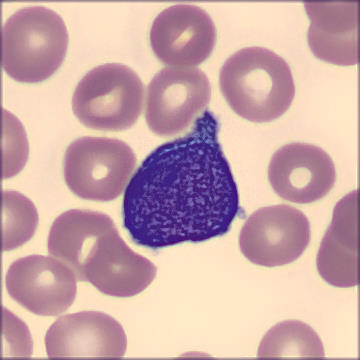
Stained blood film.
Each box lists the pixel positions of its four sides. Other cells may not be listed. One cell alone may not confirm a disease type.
left=122, top=110, right=242, bottom=252: acute promyelocytic leukemia (AML-M3) cell